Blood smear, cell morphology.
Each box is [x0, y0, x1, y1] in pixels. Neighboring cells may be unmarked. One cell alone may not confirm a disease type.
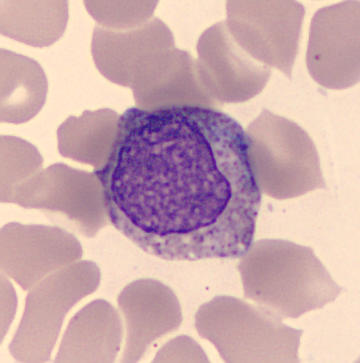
[95, 102, 260, 262]: myelocyte